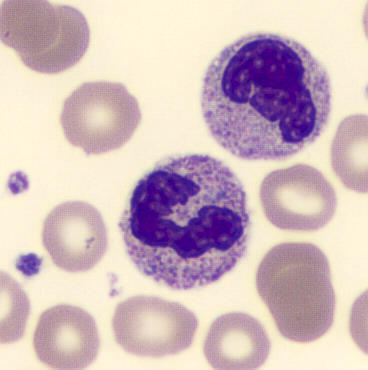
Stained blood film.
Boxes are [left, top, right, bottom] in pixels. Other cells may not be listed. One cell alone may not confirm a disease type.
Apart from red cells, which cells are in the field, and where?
Neutrophil: [118, 151, 255, 293]
Neutrophil: [198, 29, 334, 165]